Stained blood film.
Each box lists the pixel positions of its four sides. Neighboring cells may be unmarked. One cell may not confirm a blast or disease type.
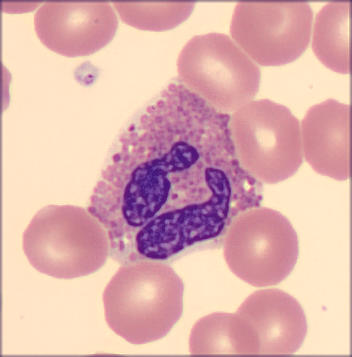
Eosinophil: left=87, top=81, right=263, bottom=265